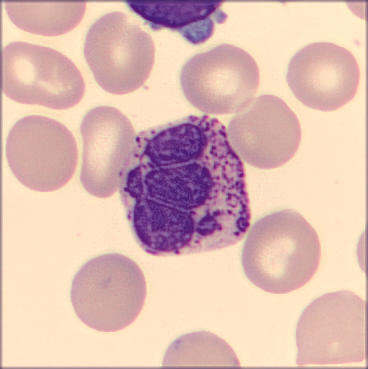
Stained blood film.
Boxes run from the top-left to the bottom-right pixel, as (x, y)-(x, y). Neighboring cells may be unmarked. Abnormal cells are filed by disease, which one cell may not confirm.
Basophil: (119, 114)-(253, 259)